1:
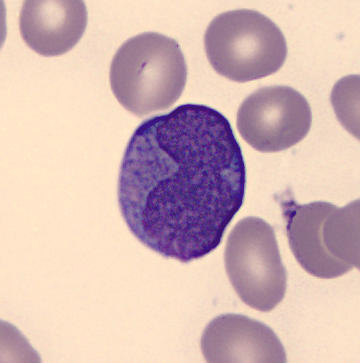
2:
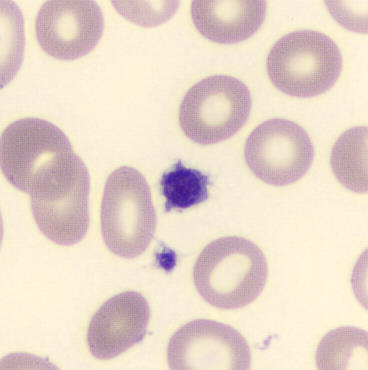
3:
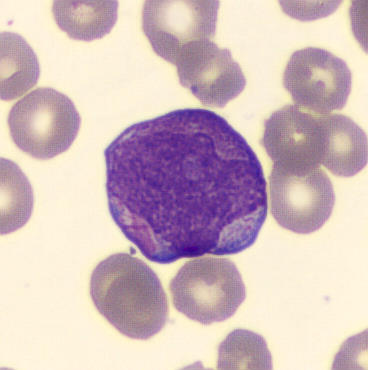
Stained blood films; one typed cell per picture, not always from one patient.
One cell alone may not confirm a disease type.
1: myeloblast
2: giant platelet
3: acute promyelocytic leukemia (AML-M3) cell